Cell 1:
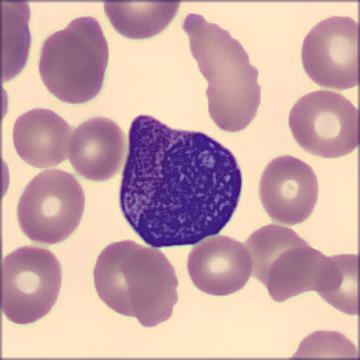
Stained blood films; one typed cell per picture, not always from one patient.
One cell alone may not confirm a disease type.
Acute promyelocytic leukemia (AML-M3) cell.
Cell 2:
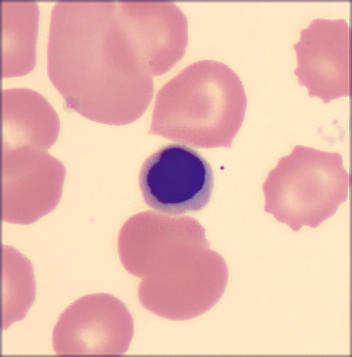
Erythroblast.
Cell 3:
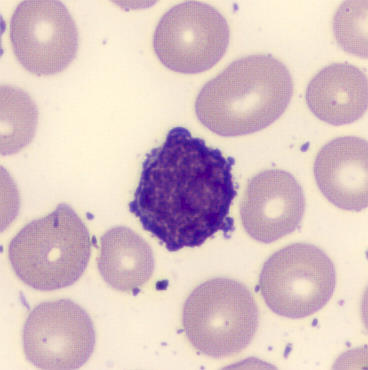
Lymphoblast.
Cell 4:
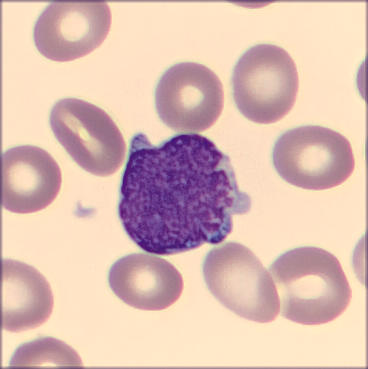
Lymphoblast.